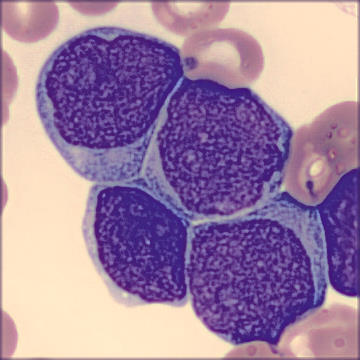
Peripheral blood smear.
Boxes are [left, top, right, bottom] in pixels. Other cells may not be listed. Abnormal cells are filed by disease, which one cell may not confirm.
5 cells are marked: undifferentiated blast (5).
[34, 25, 184, 181]: undifferentiated blast
[82, 183, 192, 308]: undifferentiated blast
[154, 78, 293, 218]: undifferentiated blast
[187, 194, 328, 348]: undifferentiated blast
[316, 164, 359, 300]: undifferentiated blast